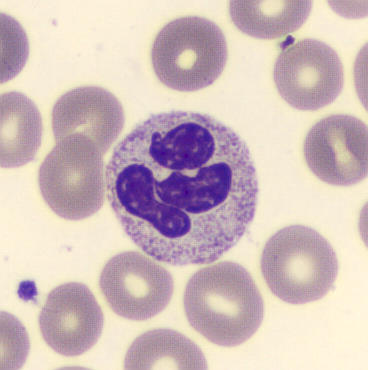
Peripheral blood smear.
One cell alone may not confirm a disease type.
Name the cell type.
Neutrophil.